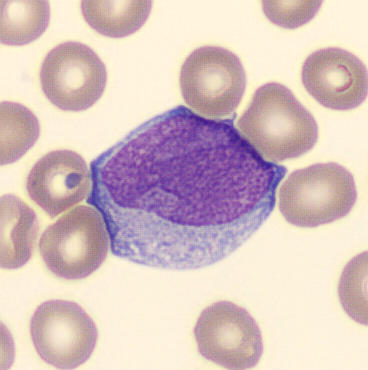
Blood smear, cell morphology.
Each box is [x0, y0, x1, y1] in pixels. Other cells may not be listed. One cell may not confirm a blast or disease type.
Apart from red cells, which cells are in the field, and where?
Monoblast: [84, 100, 287, 277]